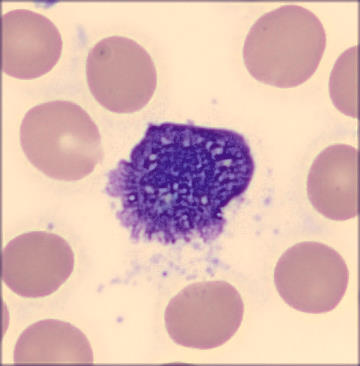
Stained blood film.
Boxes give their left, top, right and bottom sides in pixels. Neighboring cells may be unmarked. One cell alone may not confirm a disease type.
Lysed cell: left=103, top=118, right=256, bottom=252